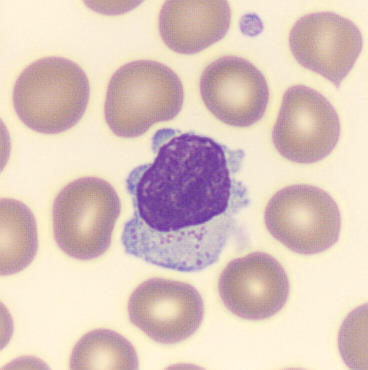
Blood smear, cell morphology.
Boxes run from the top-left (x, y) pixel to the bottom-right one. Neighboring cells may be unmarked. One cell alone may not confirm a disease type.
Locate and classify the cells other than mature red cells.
Large granular lymphocyte: (120, 125) to (247, 273)